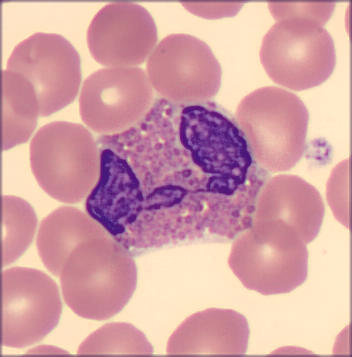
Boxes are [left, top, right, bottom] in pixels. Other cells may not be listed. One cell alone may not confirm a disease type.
Microscope photo of a blood film.
Eosinophil: [85, 94, 264, 253]